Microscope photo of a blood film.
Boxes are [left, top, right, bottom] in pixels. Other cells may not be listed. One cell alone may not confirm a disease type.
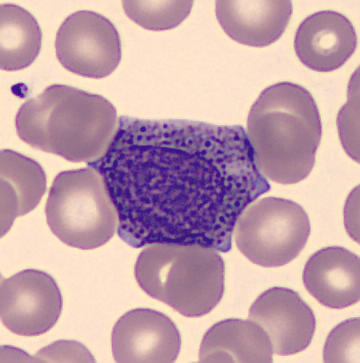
Myelocyte: [95, 114, 269, 254]